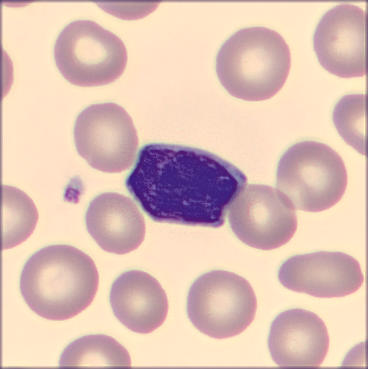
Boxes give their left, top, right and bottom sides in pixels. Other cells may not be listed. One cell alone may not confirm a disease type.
Microscope photo of a blood film.
left=127, top=140, right=247, bottom=227: chronic lymphocytic leukemia cell